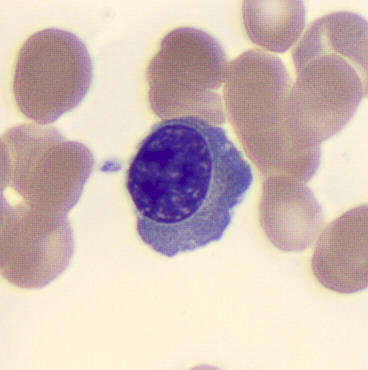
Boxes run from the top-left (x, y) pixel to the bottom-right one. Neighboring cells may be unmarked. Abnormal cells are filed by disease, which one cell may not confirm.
Blood smear, cell morphology.
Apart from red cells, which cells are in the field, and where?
Erythroblast: (124, 109) to (256, 262)